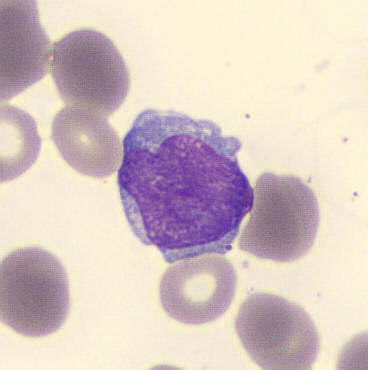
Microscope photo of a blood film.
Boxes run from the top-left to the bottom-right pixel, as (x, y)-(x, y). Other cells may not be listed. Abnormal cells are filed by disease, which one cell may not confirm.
Monoblast: (113, 108)-(254, 263)